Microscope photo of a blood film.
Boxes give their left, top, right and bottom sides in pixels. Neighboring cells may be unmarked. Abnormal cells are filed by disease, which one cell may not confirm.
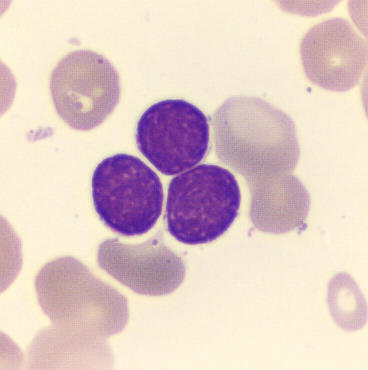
3 cells are marked: follicular lymphoma cell (3).
Follicular lymphoma cell: left=88, top=152, right=163, bottom=237
Follicular lymphoma cell: left=133, top=96, right=212, bottom=174
Follicular lymphoma cell: left=163, top=163, right=243, bottom=246